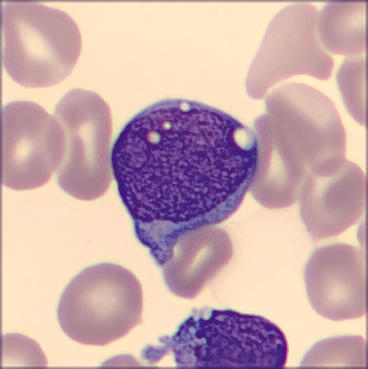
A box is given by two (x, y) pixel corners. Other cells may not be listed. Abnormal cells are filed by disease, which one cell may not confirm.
Microscope photo of a blood film.
(108, 96)-(258, 265): myeloblast